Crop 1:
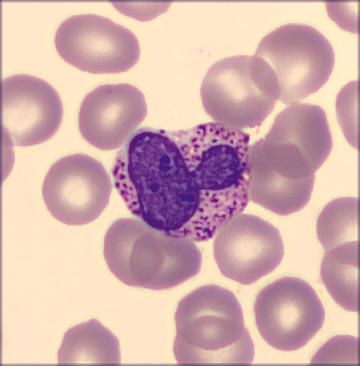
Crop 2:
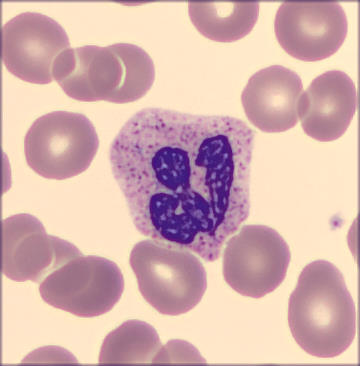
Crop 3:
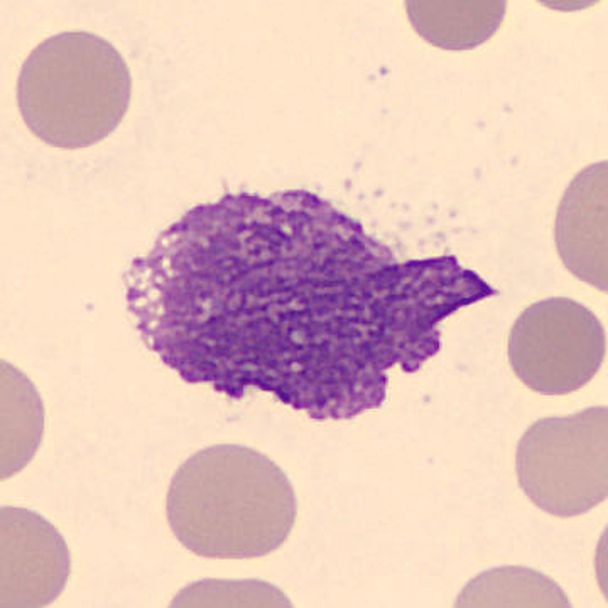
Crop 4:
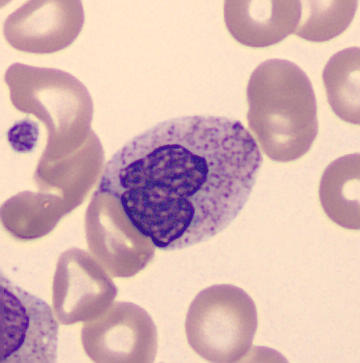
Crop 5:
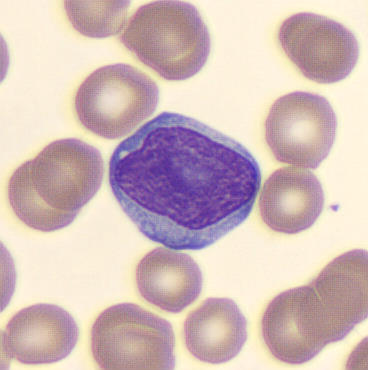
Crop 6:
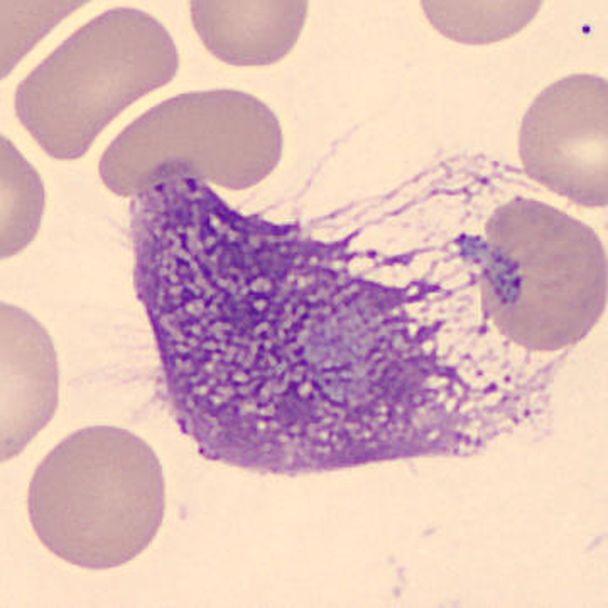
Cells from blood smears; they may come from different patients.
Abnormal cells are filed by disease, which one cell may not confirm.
Crop 1: basophil
Crop 2: neutrophil
Crop 3: lysed cell
Crop 4: metamyelocyte
Crop 5: lymphoblast
Crop 6: lysed cell